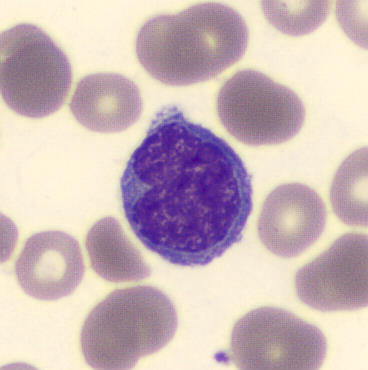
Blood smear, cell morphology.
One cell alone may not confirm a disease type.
The cell is a monocyte.